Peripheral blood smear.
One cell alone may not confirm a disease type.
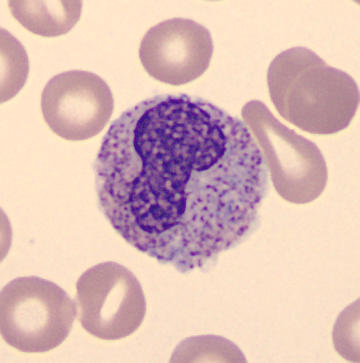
This is a metamyelocyte.